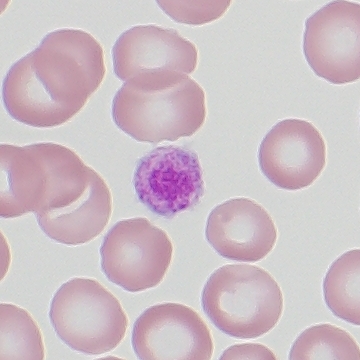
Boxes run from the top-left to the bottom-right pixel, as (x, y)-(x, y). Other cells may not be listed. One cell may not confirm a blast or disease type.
Blood smear, cell morphology.
(128, 141)-(210, 221): giant platelet